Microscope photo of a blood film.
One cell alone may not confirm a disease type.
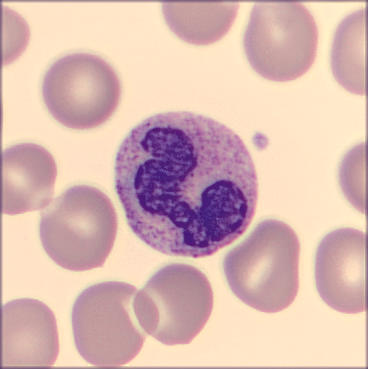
This is a neutrophil.